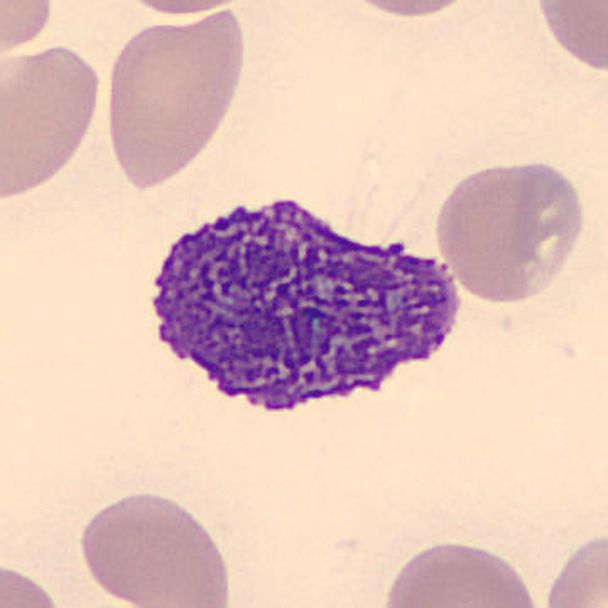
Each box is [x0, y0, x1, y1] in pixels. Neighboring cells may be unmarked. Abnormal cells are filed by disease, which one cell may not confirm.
Microscope photo of a blood film.
Lysed cell: [149, 197, 451, 418]